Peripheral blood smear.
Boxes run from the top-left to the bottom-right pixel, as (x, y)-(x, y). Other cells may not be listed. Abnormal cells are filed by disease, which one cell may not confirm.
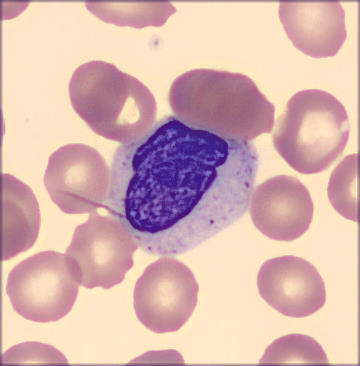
Metamyelocyte: (106, 116)-(259, 258)